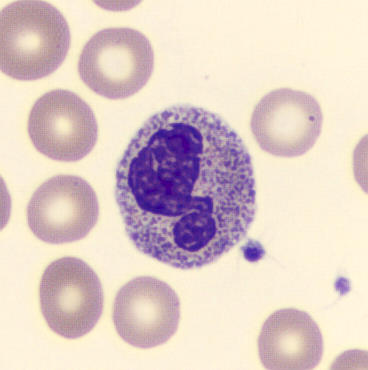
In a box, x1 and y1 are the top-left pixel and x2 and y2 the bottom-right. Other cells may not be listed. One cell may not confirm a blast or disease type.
Microscope photo of a blood film.
Neutrophil: x1=112 y1=103 x2=259 y2=271